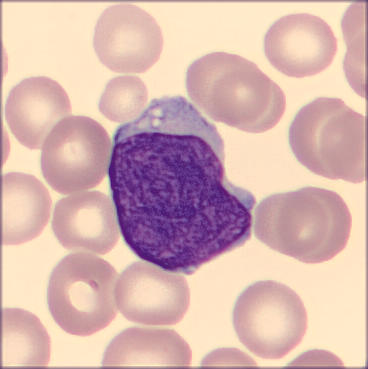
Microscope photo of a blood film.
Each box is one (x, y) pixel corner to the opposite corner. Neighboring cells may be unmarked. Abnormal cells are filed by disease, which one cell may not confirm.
(104, 95) to (254, 275): Sézary cell